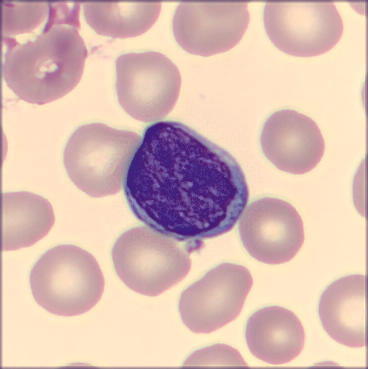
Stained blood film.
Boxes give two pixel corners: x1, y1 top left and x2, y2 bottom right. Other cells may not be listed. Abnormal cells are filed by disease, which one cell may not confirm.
x1=122 y1=119 x2=249 y2=243: chronic lymphocytic leukemia cell